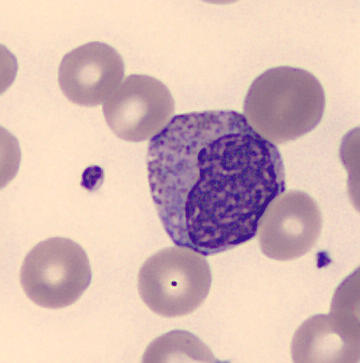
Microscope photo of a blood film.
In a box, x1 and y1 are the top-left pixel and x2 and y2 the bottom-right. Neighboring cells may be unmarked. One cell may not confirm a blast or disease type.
Myelocyte: x1=145 y1=106 x2=285 y2=255